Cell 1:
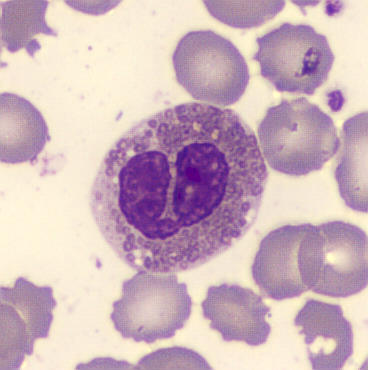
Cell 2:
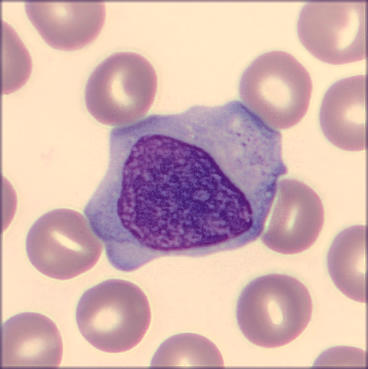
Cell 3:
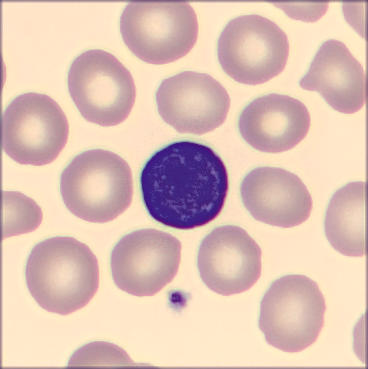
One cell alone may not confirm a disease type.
Separate pictures from peripheral blood smears.
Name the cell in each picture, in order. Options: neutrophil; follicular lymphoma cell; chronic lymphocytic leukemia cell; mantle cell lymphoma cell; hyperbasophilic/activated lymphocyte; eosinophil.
Cell 1: eosinophil
Cell 2: hyperbasophilic/activated lymphocyte
Cell 3: chronic lymphocytic leukemia cell